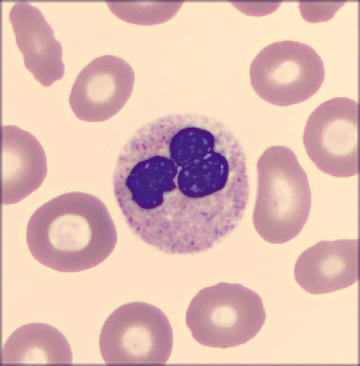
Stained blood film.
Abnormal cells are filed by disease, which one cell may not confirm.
Neutrophil.